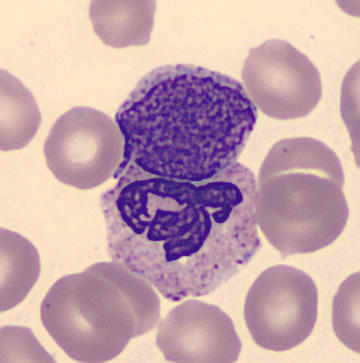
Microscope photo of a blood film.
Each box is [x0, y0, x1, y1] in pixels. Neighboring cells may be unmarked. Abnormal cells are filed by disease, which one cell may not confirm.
[112, 62, 258, 180]: myelocyte